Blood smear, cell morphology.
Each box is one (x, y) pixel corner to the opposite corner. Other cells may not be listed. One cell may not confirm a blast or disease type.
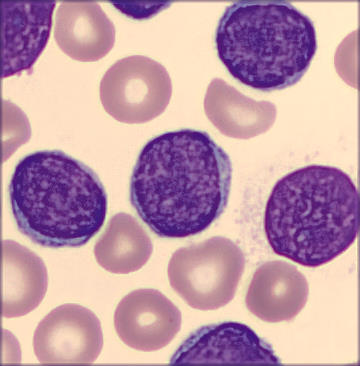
Chronic lymphocytic leukemia cell: (6, 147) to (108, 248)
Chronic lymphocytic leukemia cell: (127, 126) to (233, 238)
Chronic lymphocytic leukemia cell: (162, 321) to (288, 365)
Chronic lymphocytic leukemia cell: (213, 0) to (317, 89)
4 cells are marked: chronic lymphocytic leukemia cell (4).